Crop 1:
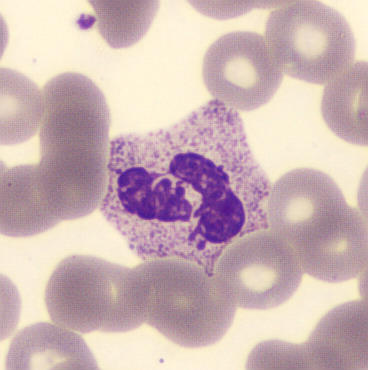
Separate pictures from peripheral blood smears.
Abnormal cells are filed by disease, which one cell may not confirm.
Neutrophil.
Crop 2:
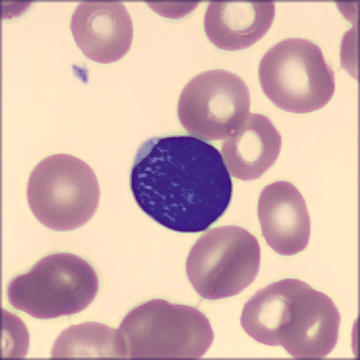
Undifferentiated blast.
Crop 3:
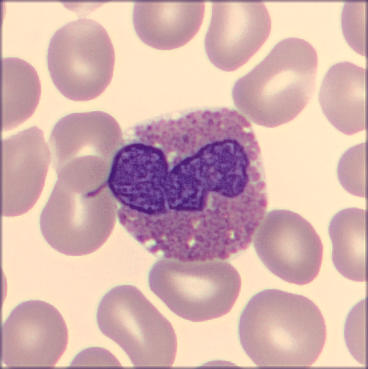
Eosinophil.